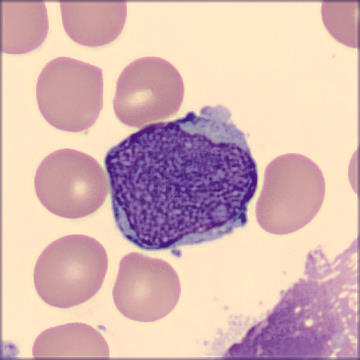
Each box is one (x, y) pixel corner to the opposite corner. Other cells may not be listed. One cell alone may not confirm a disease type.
Blood smear, cell morphology.
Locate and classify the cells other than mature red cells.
Undifferentiated blast: (103, 103) to (260, 252)
Lysed cell: (194, 242) to (353, 360)